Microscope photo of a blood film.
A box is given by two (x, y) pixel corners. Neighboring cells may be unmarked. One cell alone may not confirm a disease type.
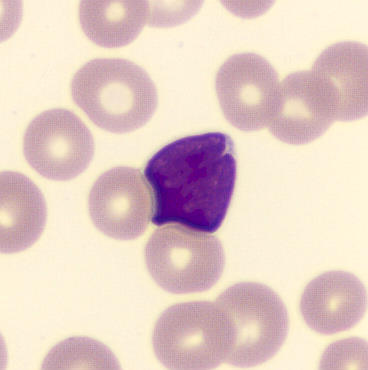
(143, 128)-(239, 233): follicular lymphoma cell